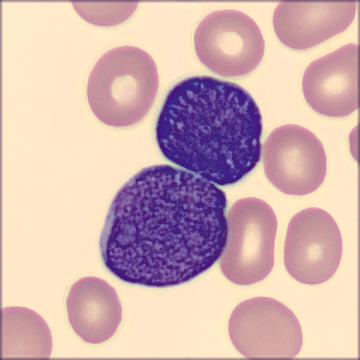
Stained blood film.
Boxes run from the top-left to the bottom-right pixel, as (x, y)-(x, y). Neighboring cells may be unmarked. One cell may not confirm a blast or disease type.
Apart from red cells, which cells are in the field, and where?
Undifferentiated blast: (99, 163)-(232, 288)
Undifferentiated blast: (154, 74)-(264, 187)